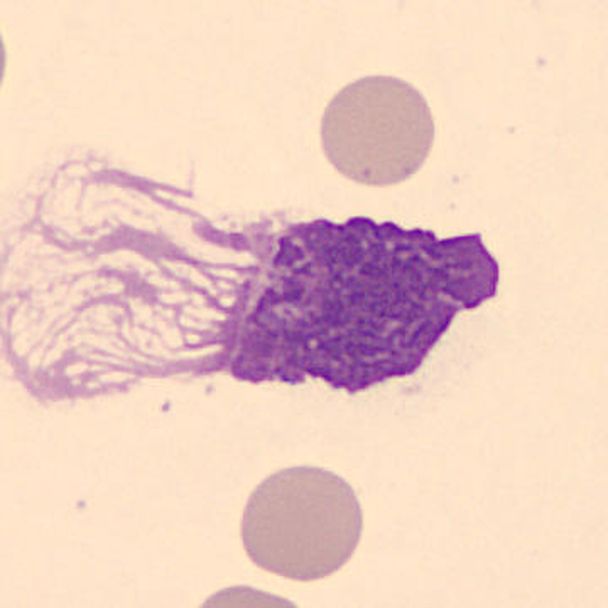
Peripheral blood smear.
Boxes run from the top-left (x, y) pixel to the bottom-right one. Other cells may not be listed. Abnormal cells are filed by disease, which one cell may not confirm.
Lysed cell: (16, 183) to (496, 396)